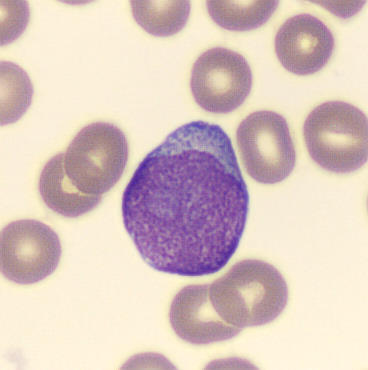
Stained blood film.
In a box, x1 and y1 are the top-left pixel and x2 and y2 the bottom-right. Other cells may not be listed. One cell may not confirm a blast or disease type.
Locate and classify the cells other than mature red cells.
Undifferentiated blast: x1=120 y1=119 x2=253 y2=277